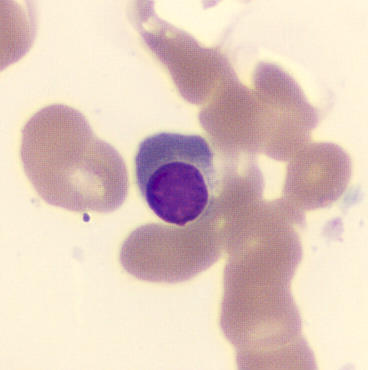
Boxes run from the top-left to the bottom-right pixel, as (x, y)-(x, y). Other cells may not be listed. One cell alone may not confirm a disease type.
Blood smear, cell morphology.
Erythroblast: (132, 127)-(215, 224)